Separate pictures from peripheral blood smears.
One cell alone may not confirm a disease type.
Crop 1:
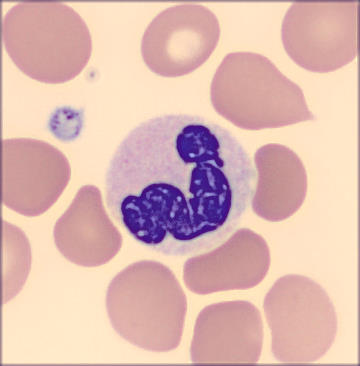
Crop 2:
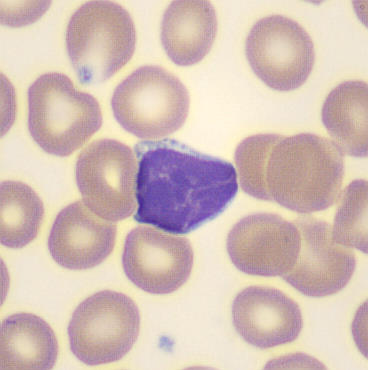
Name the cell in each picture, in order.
Crop 1: neutrophil
Crop 2: chronic lymphocytic leukemia cell